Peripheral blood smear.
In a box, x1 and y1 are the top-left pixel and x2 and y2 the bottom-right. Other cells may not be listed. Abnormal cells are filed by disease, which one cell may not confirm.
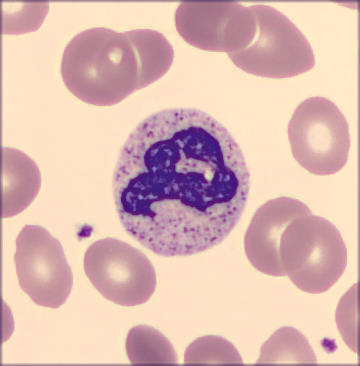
x1=111 y1=104 x2=251 y2=258: neutrophil